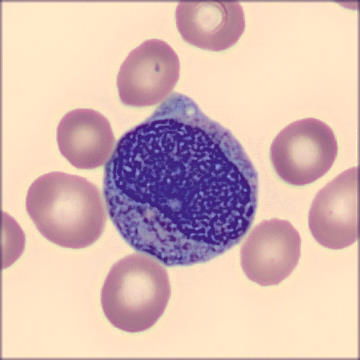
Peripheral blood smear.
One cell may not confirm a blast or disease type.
The cell is an acute promyelocytic leukemia (AML-M3) cell.